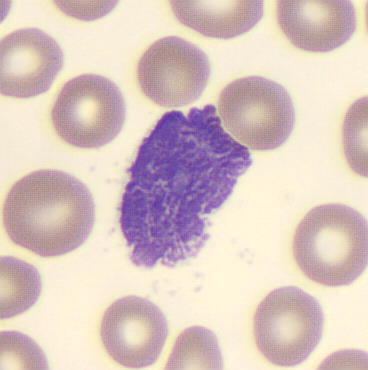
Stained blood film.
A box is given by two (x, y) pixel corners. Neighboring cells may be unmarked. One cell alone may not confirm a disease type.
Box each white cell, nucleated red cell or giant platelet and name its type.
Lysed cell: (113, 103)-(254, 271)